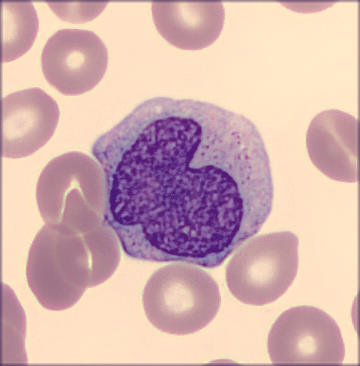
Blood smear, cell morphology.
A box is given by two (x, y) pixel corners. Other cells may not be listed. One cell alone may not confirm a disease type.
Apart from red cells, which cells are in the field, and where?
Monocyte: (91, 95)-(275, 270)